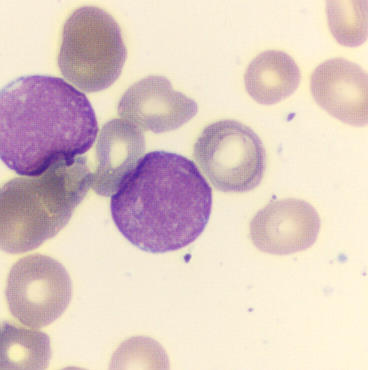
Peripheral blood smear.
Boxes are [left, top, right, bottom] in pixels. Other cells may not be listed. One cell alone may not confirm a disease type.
Lymphoblast: [0, 71, 98, 176]
Lymphoblast: [109, 146, 214, 255]